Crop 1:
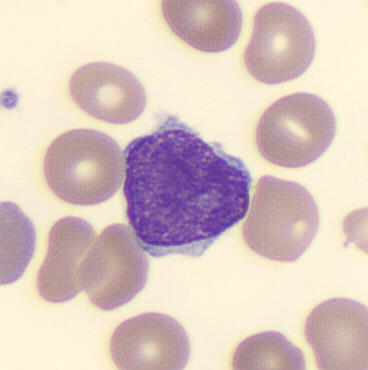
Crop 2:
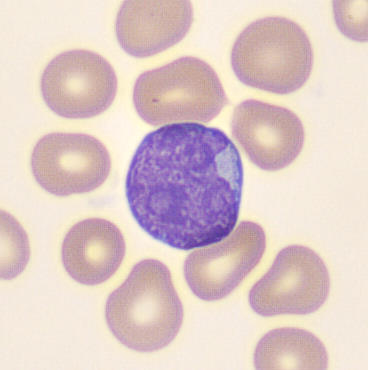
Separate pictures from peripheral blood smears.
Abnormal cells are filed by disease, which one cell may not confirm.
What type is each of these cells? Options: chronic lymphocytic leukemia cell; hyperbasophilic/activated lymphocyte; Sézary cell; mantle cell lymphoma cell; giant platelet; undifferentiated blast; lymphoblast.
Crop 1: mantle cell lymphoma cell
Crop 2: undifferentiated blast